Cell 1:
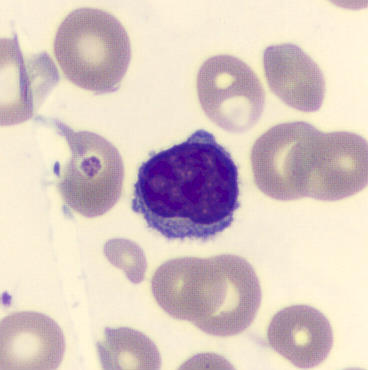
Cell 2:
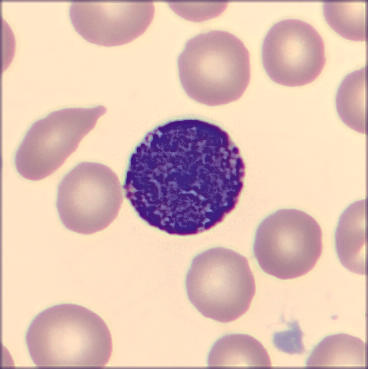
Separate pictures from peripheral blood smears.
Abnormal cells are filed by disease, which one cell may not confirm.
Cell 1: lymphocyte
Cell 2: basophil